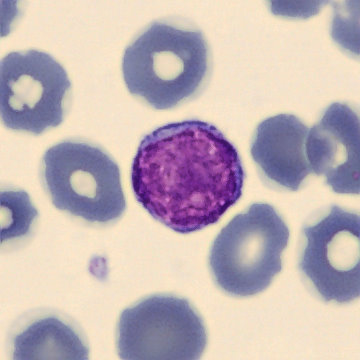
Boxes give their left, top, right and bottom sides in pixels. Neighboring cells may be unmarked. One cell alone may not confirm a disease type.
Stained blood film.
Chronic lymphocytic leukemia cell: left=129, top=116, right=245, bottom=234